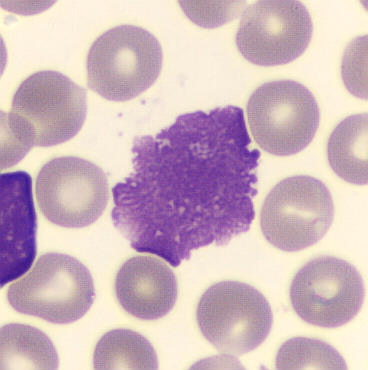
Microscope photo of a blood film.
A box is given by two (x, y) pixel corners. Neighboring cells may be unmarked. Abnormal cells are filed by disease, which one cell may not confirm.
Lysed cell: (110, 105)-(261, 267)